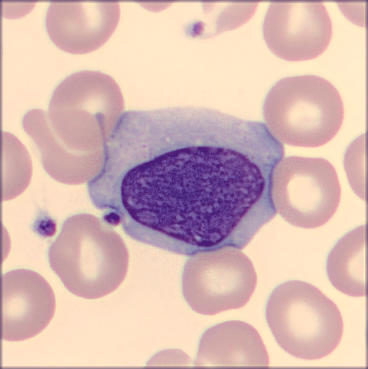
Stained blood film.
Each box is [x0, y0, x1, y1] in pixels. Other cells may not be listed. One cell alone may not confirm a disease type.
Hyperbasophilic/activated lymphocyte: [85, 103, 286, 258]